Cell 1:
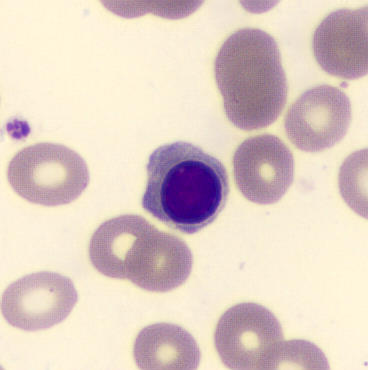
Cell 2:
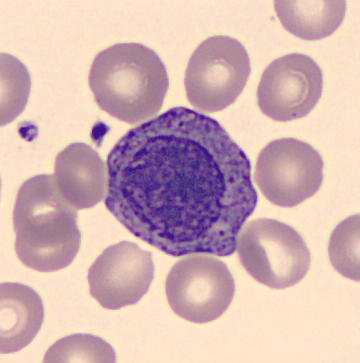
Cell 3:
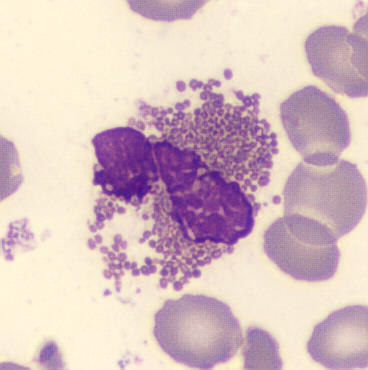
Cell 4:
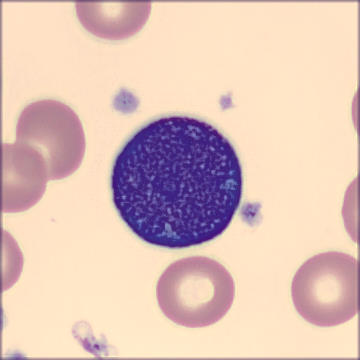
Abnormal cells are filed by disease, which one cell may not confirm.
Cells from blood smears; they may come from different patients.
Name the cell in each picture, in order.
Cell 1: erythroblast
Cell 2: myelocyte
Cell 3: eosinophil
Cell 4: undifferentiated blast